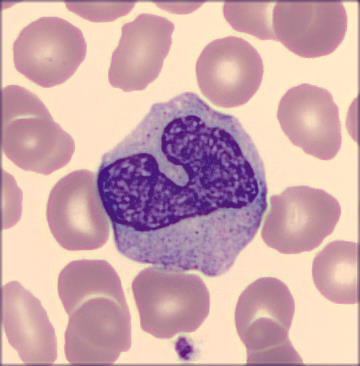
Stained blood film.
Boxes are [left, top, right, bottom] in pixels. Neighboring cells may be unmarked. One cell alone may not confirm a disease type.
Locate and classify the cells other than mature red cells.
Monocyte: [93, 90, 270, 278]